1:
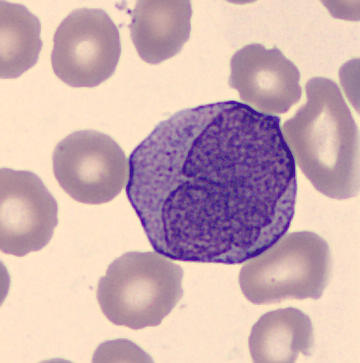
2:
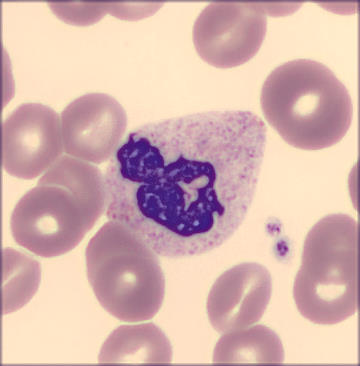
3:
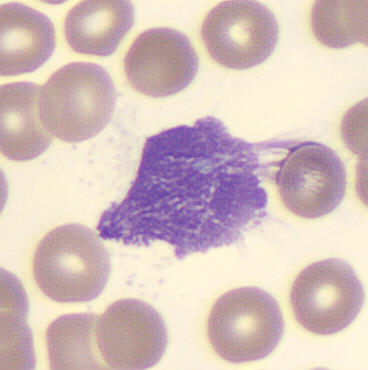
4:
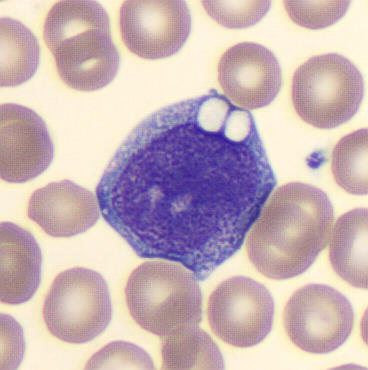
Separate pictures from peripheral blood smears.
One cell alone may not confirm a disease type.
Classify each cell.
1: acute promyelocytic leukemia (AML-M3) cell
2: neutrophil
3: lysed cell
4: monoblast